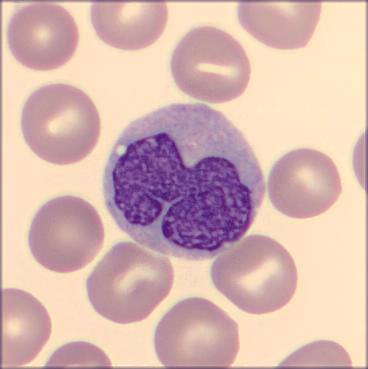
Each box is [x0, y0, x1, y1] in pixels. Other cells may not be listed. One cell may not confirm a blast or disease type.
Blood smear, cell morphology.
Monocyte: [101, 101, 264, 262]